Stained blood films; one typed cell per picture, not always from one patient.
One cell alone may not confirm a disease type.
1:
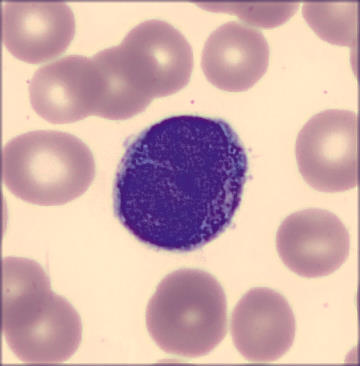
Acute promyelocytic leukemia (AML-M3) cell.
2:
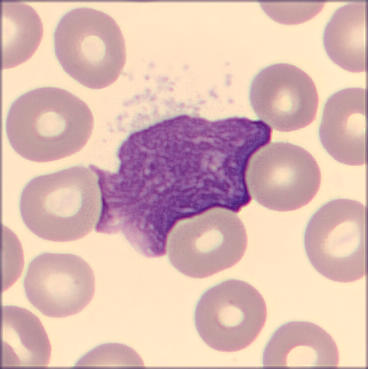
Lysed cell.